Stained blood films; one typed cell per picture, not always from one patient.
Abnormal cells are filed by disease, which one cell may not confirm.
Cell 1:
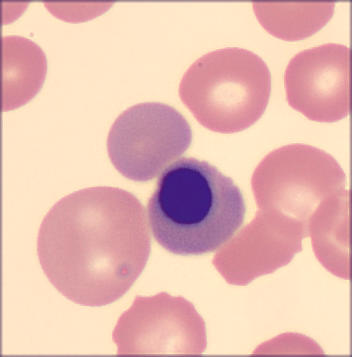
Erythroblast.
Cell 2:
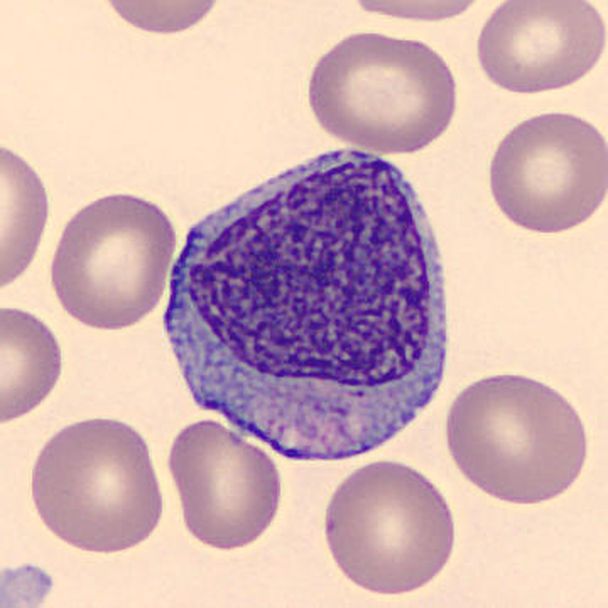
Monoblast.
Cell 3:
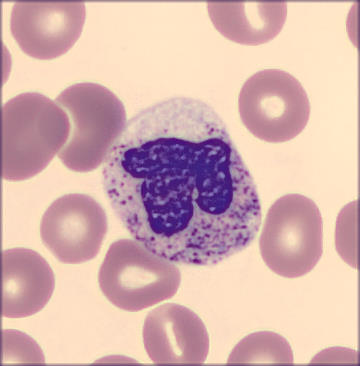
Neutrophil.
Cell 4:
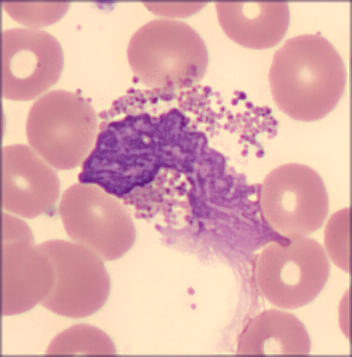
Eosinophil.
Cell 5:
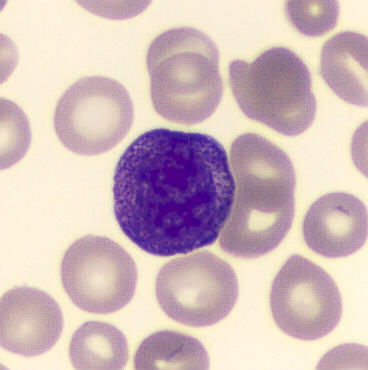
Myelocyte.
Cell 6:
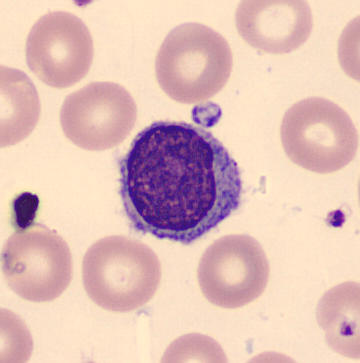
Marginal zone lymphoma cell.
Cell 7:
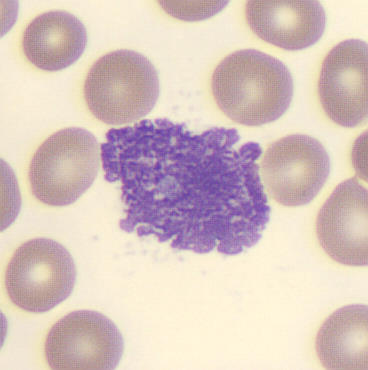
Lysed cell.
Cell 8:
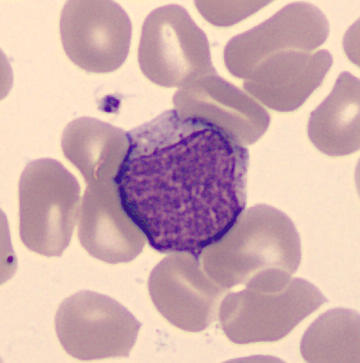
Myelocyte.